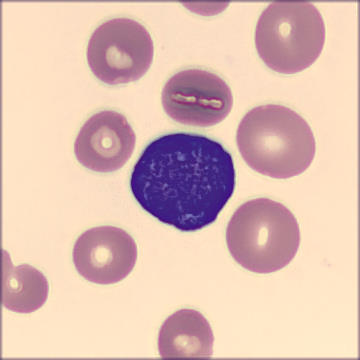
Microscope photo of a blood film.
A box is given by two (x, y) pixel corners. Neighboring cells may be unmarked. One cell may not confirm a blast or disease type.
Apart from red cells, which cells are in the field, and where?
Lymphoblast: (128, 130)-(237, 233)